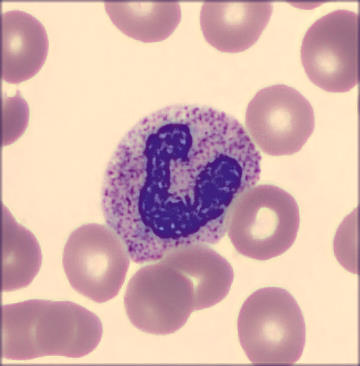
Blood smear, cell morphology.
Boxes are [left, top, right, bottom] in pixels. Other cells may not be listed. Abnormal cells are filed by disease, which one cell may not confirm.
Neutrophil: [99, 99, 260, 263]